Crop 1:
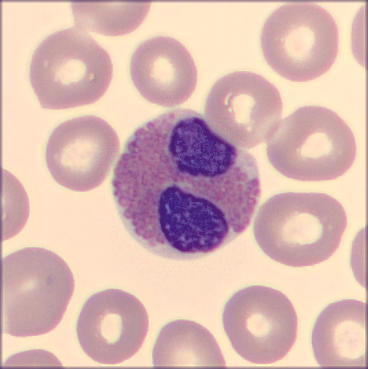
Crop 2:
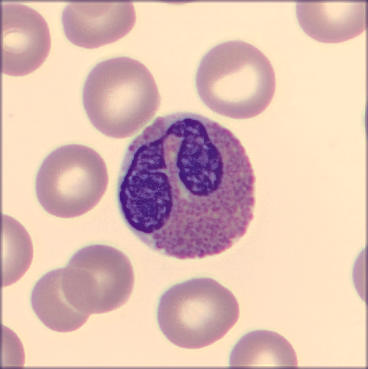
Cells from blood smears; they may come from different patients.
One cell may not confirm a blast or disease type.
Crop 1: eosinophil
Crop 2: eosinophil